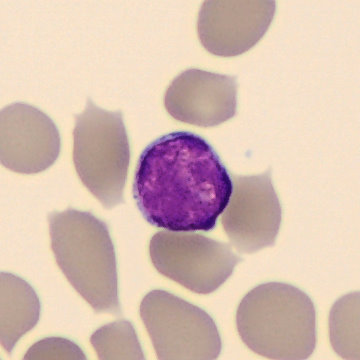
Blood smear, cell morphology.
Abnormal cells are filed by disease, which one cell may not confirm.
This is a chronic lymphocytic leukemia cell.